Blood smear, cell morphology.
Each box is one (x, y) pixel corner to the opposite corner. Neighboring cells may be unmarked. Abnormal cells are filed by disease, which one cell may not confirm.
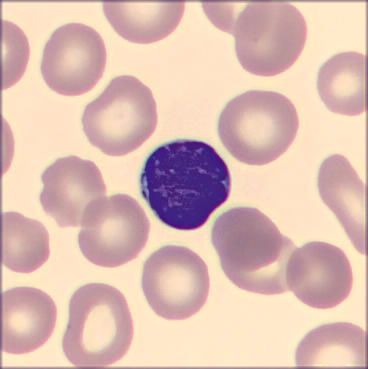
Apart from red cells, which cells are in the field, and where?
Chronic lymphocytic leukemia cell: (139, 136) to (231, 229)